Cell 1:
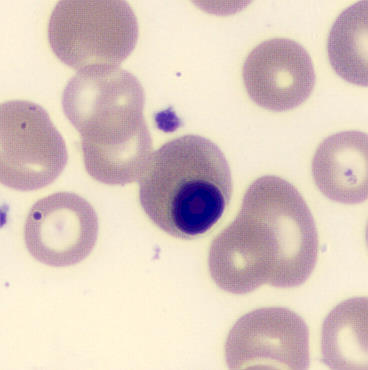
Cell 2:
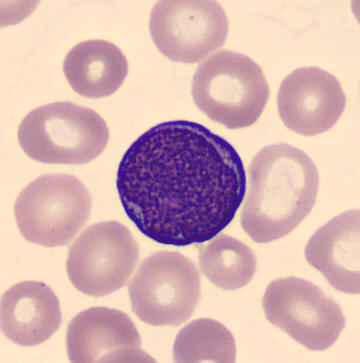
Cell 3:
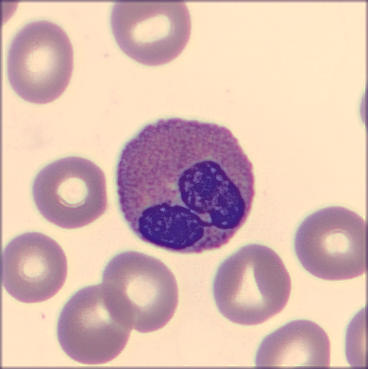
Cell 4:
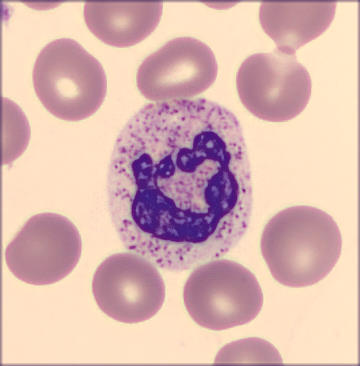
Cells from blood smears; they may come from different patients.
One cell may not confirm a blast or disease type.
Cell 1: erythroblast
Cell 2: myeloblast
Cell 3: eosinophil
Cell 4: neutrophil